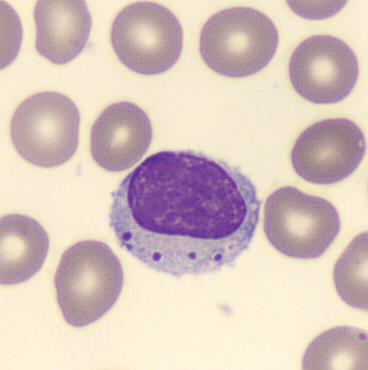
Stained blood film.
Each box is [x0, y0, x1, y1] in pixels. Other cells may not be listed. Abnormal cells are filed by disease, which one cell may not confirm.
Large granular lymphocyte: [107, 144, 262, 279]